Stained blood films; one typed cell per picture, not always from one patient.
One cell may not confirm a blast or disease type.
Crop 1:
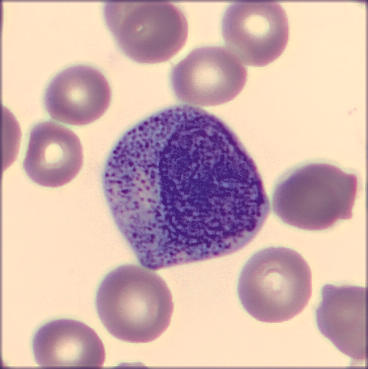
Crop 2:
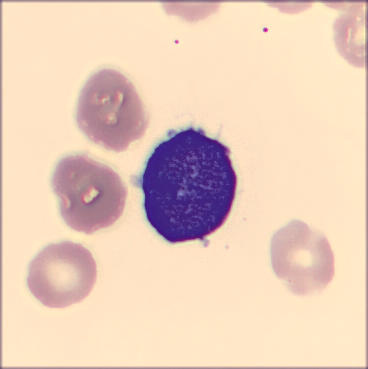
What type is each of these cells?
Crop 1: promyelocyte
Crop 2: lymphoblast